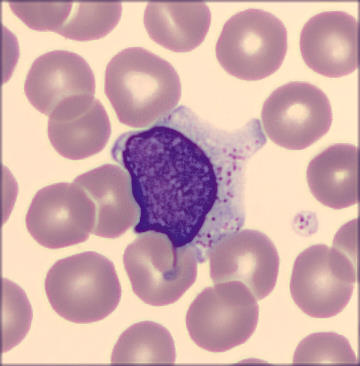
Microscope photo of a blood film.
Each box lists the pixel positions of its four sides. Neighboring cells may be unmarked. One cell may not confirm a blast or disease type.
Large granular lymphocyte: left=119, top=104, right=245, bottom=257